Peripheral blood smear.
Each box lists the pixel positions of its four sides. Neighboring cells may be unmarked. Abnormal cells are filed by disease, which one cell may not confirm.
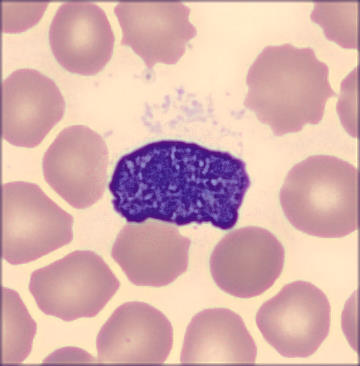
Lysed cell: left=107, top=133, right=250, bottom=231